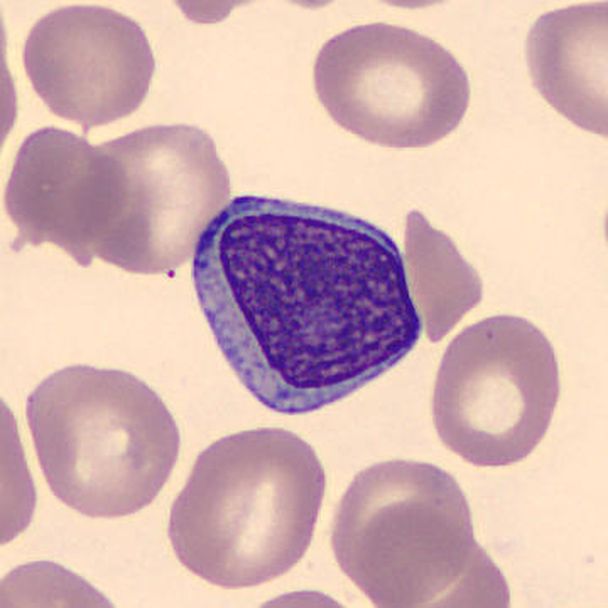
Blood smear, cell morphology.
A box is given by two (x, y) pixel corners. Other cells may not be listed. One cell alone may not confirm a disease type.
Myeloblast: (138, 153)-(438, 433)